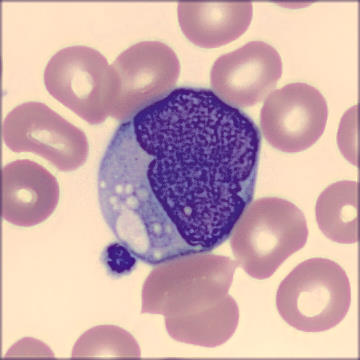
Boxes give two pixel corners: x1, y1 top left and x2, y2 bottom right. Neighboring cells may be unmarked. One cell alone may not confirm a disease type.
Peripheral blood smear.
x1=96 y1=85 x2=263 y2=264: myeloblast